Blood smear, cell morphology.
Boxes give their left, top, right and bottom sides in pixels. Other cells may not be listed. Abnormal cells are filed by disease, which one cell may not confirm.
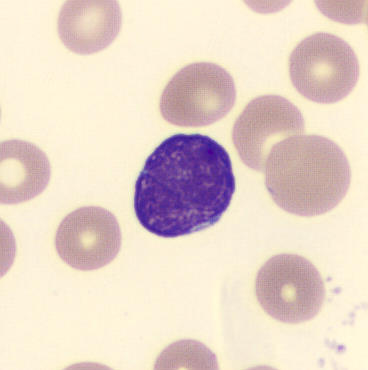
Lymphocyte: left=131, top=130, right=237, bottom=239